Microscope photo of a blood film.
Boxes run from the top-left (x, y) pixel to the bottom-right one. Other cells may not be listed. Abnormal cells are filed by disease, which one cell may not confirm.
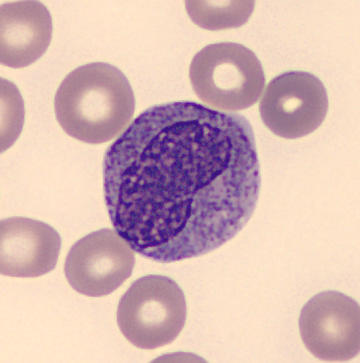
(102, 98) to (262, 263): myelocyte